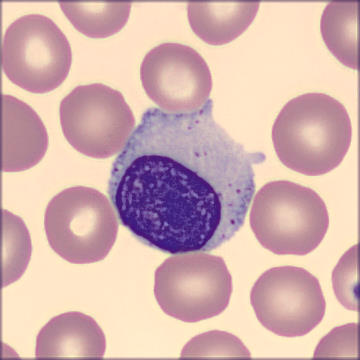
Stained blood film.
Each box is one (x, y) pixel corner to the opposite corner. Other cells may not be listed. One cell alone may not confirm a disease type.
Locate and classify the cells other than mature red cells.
Large granular lymphocyte: (107, 101) to (255, 254)